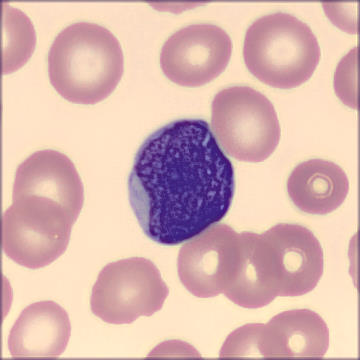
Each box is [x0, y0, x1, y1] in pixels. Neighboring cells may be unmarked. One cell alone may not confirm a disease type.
Stained blood film.
[126, 116, 237, 245]: undifferentiated blast